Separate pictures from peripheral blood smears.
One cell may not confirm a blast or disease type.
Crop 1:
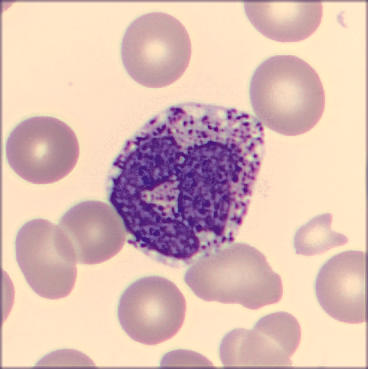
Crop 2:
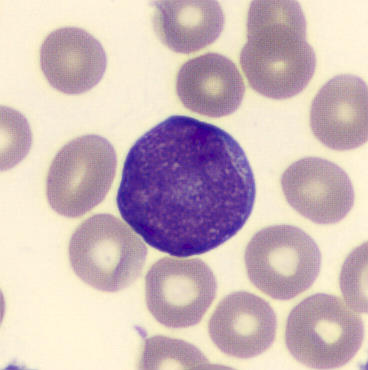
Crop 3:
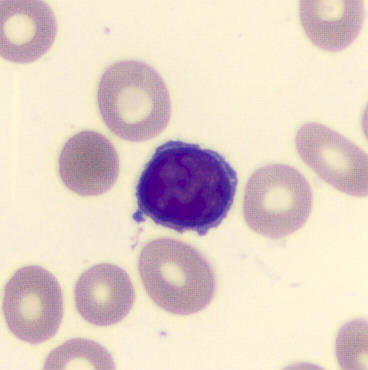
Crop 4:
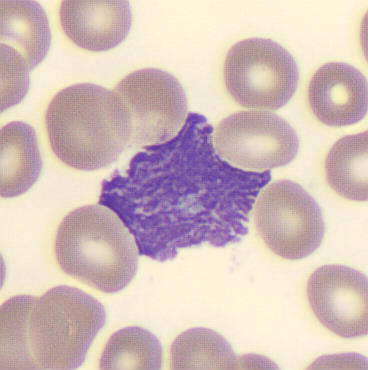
Crop 1: basophil
Crop 2: myeloblast
Crop 3: lymphocyte
Crop 4: lysed cell